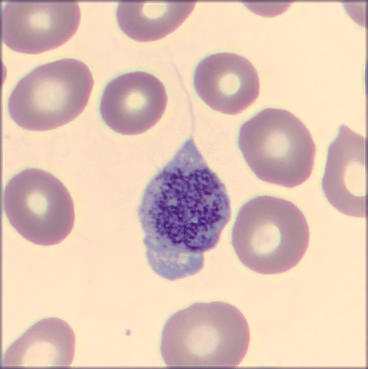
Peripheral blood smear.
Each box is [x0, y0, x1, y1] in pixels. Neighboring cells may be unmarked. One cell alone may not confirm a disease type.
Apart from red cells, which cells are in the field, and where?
Giant platelet: [133, 138, 231, 280]